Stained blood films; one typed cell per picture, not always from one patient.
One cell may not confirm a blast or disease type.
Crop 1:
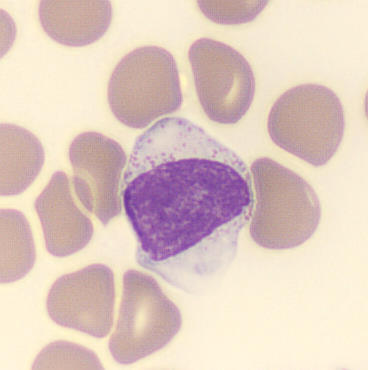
Large granular lymphocyte.
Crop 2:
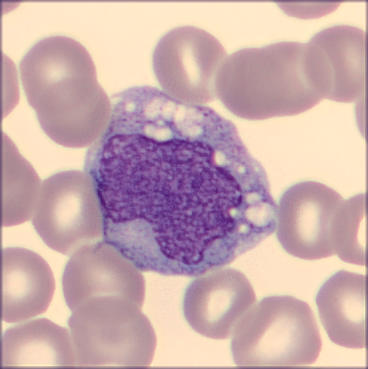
Monocyte.
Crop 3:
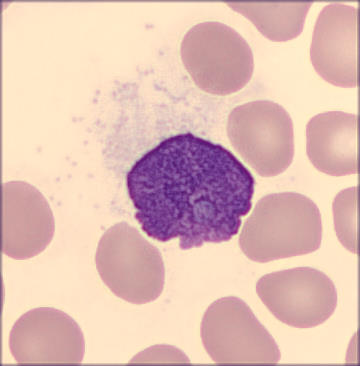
Lysed cell.
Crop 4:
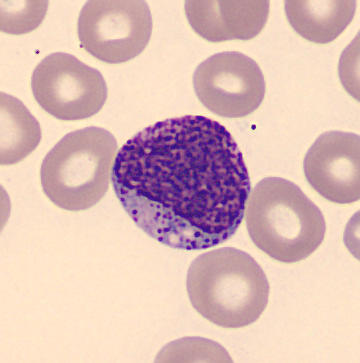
Myelocyte.